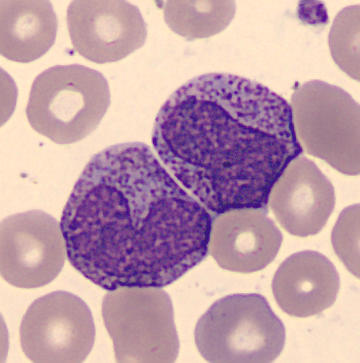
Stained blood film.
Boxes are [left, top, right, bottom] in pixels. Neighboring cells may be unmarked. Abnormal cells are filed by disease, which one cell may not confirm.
[57, 140, 212, 292]: metamyelocyte
[150, 70, 298, 214]: metamyelocyte